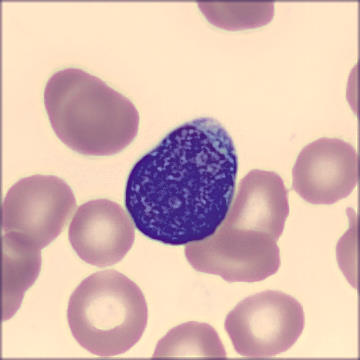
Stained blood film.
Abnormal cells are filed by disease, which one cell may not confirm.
The cell is an undifferentiated blast.